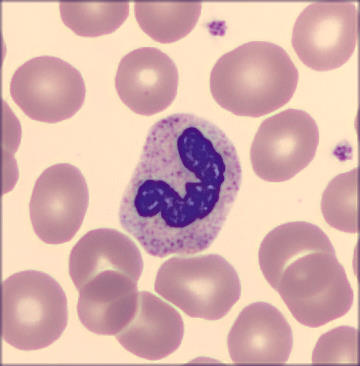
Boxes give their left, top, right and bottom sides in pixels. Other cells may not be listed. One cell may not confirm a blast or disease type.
Microscope photo of a blood film.
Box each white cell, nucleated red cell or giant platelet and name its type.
Neutrophil: left=119, top=113, right=243, bottom=258